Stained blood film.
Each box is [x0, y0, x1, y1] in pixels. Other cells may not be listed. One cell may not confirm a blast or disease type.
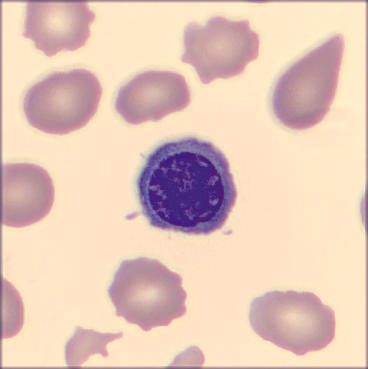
Erythroblast: [134, 134, 237, 237]